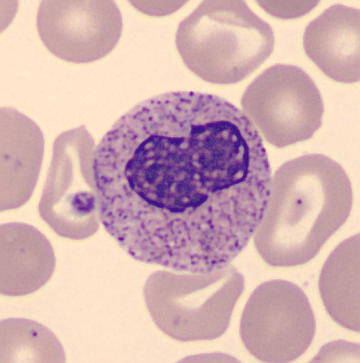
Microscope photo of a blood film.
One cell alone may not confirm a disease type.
The cell is a metamyelocyte.